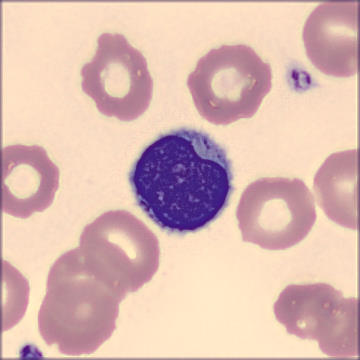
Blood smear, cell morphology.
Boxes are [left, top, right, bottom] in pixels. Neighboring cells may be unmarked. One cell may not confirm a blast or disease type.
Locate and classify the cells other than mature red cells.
Large granular lymphocyte: [128, 125, 235, 234]